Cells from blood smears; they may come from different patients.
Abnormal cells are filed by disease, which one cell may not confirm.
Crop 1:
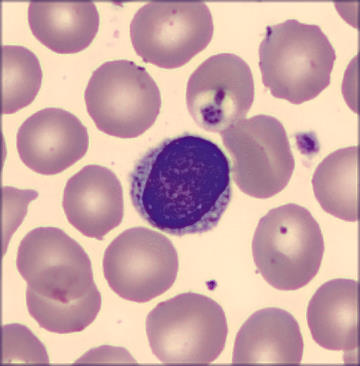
Large granular lymphocyte.
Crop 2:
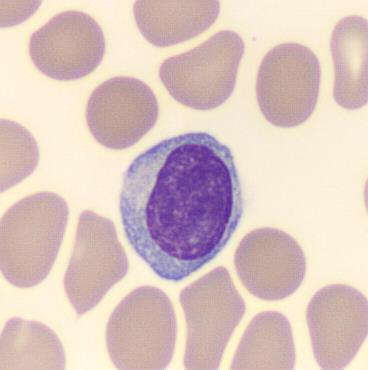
Hyperbasophilic/activated lymphocyte.
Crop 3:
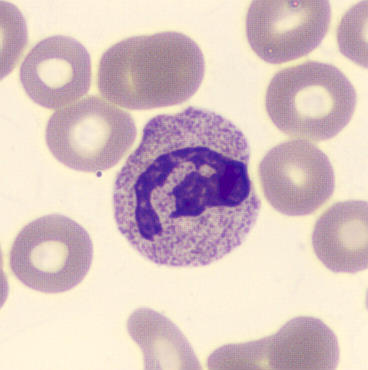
Neutrophil.
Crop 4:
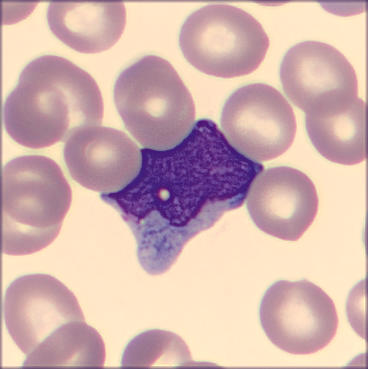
Lymphoblast.
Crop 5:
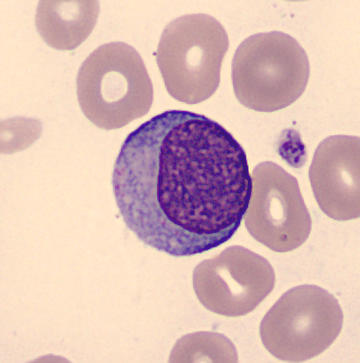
Hyperbasophilic/activated lymphocyte.
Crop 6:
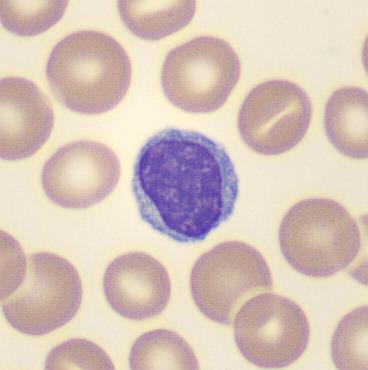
Chronic lymphocytic leukemia cell.